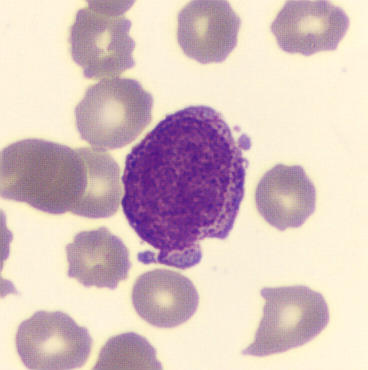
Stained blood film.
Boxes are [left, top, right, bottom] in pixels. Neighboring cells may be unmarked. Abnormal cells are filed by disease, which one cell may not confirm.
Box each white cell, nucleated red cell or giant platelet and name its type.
Acute promyelocytic leukemia (AML-M3) cell: [120, 103, 251, 266]